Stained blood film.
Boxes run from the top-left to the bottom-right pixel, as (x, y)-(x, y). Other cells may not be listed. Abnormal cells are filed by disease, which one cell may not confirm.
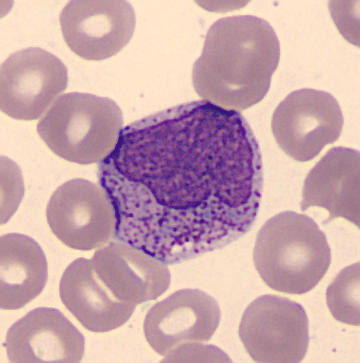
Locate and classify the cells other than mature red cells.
Myelocyte: (96, 98)-(266, 264)